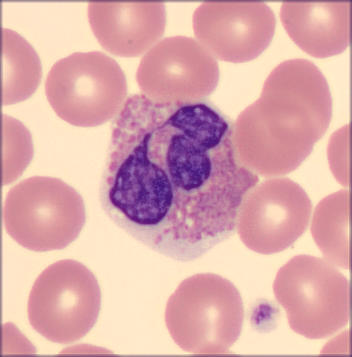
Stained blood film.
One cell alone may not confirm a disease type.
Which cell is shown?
This is an eosinophil.